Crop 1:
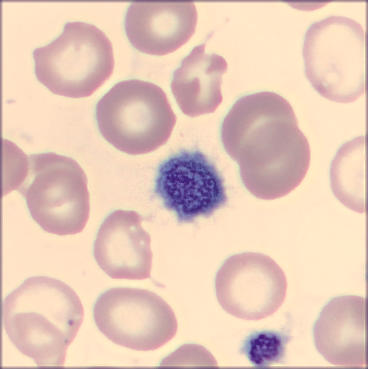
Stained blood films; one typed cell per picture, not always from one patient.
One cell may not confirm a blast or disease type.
Giant platelet.
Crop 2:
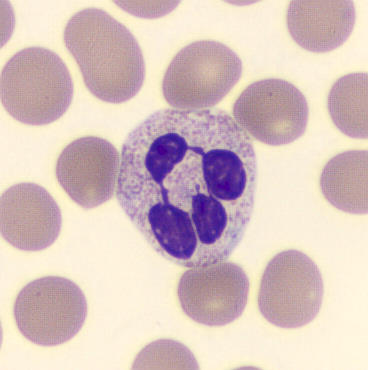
Neutrophil.
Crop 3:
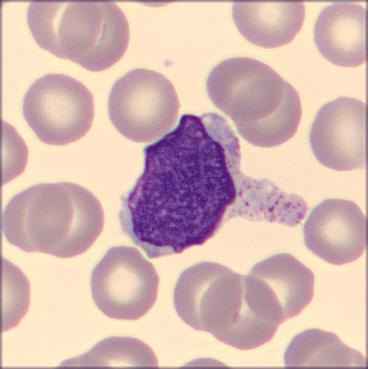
Large granular lymphocyte.